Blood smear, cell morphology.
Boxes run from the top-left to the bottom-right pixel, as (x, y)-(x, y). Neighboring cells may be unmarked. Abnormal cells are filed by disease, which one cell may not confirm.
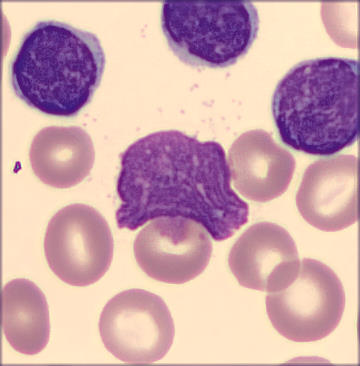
Chronic lymphocytic leukemia cell: (9, 16)-(106, 119)
Lysed cell: (94, 121)-(253, 268)
Chronic lymphocytic leukemia cell: (154, 0)-(270, 68)
Chronic lymphocytic leukemia cell: (268, 55)-(358, 154)
4 cells are marked: chronic lymphocytic leukemia cell (3) and lysed cell (1).